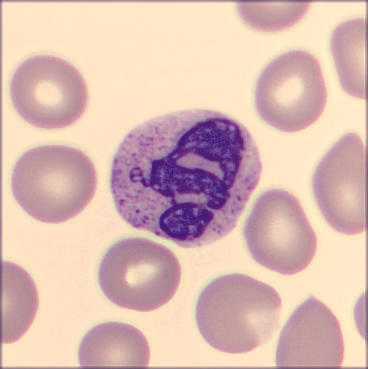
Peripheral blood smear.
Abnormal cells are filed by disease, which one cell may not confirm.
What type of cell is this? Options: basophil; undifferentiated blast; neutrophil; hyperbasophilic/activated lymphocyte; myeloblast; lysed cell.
Neutrophil.